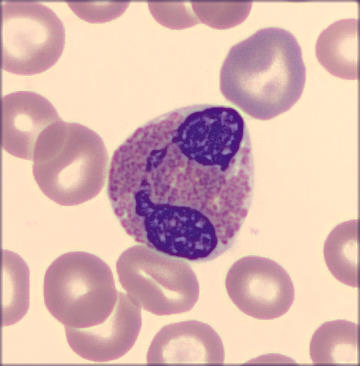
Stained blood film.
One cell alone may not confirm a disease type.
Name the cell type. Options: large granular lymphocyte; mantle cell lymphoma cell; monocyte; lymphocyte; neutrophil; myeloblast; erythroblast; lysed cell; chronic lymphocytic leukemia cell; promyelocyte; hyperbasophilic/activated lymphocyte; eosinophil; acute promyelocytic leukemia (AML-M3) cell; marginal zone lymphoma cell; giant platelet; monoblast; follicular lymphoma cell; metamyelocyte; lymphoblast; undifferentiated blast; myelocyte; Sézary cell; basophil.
This is an eosinophil.